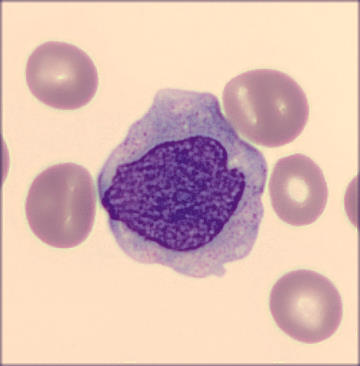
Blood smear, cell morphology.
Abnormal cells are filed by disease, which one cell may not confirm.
The cell is a monocyte.